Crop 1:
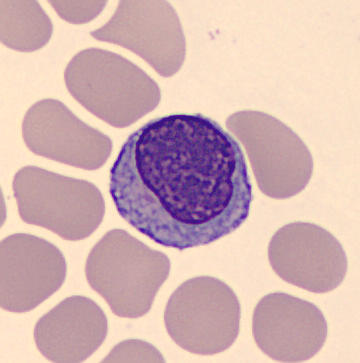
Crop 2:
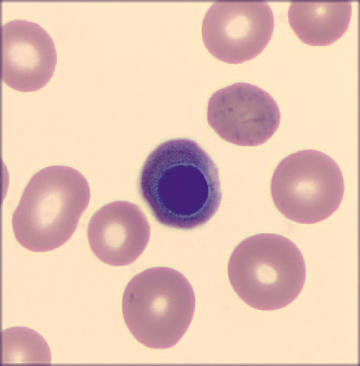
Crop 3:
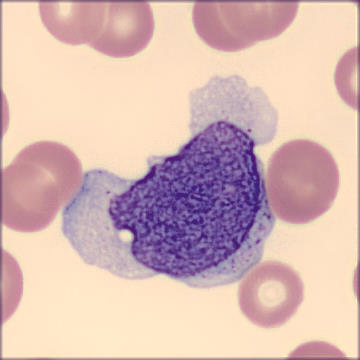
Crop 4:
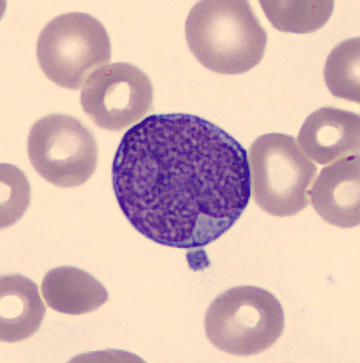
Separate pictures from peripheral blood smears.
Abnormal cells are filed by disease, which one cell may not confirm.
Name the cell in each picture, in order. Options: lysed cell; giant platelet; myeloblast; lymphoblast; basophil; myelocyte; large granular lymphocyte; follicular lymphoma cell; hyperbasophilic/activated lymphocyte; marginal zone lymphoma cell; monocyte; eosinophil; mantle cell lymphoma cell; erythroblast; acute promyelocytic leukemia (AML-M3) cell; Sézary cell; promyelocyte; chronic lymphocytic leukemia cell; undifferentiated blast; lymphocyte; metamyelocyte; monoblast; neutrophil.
Crop 1: hyperbasophilic/activated lymphocyte
Crop 2: erythroblast
Crop 3: monoblast
Crop 4: myeloblast